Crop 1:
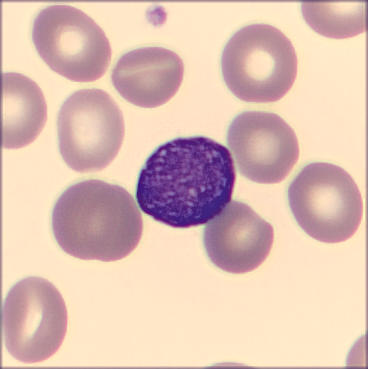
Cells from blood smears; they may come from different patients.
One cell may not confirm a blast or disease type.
Lymphoblast.
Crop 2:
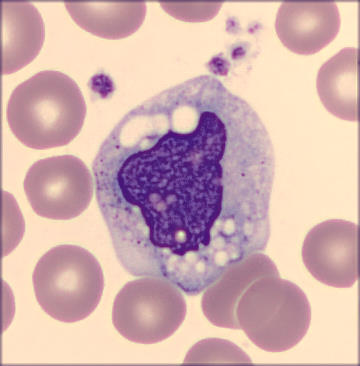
Monocyte.
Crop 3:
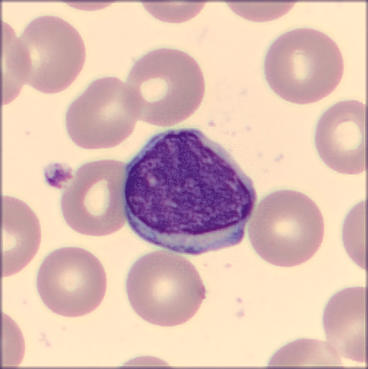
Chronic lymphocytic leukemia cell.
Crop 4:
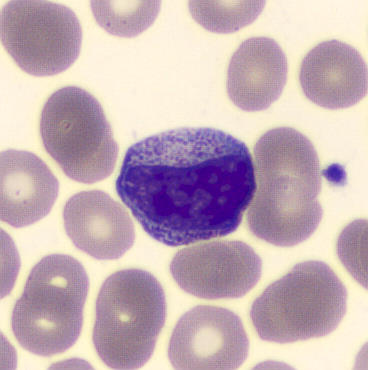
Promyelocyte.